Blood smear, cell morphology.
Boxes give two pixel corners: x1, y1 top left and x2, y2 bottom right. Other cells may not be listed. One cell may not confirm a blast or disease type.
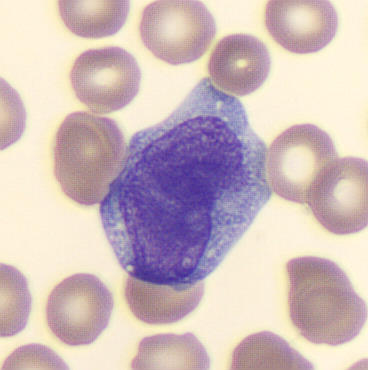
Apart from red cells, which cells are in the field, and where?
Monoblast: x1=96 y1=74 x2=277 y2=289